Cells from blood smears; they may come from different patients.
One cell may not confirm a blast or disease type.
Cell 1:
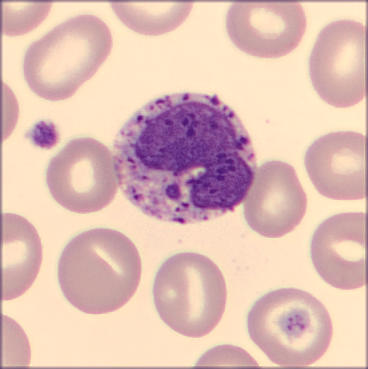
Basophil.
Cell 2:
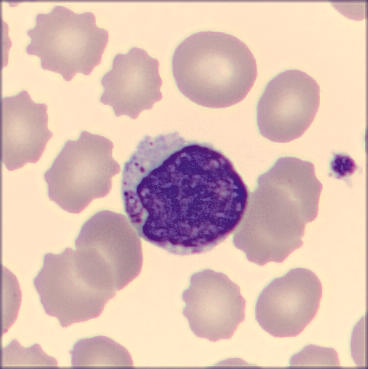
Large granular lymphocyte.